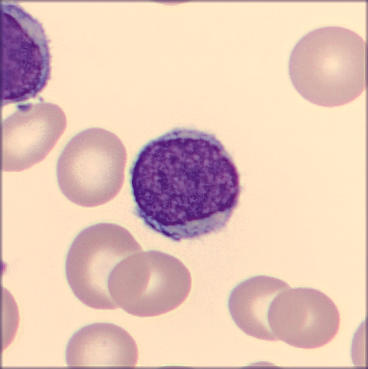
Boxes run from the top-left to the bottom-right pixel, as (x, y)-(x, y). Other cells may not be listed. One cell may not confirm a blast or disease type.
Stained blood film.
Marginal zone lymphoma cell: (129, 125)-(241, 241)